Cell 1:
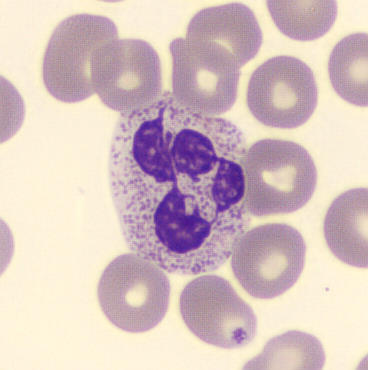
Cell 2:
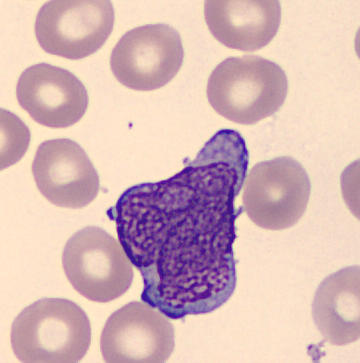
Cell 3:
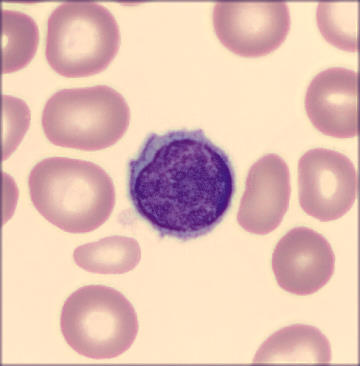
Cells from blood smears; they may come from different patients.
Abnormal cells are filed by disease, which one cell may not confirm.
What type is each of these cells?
Cell 1: neutrophil
Cell 2: lymphoblast
Cell 3: chronic lymphocytic leukemia cell